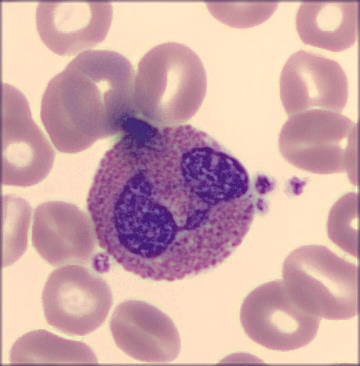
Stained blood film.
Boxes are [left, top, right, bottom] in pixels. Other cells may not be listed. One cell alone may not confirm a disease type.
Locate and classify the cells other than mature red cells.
Eosinophil: [85, 120, 255, 283]